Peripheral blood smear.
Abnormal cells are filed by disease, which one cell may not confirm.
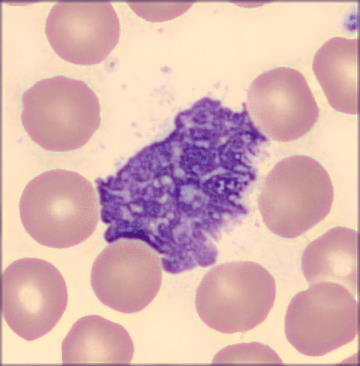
This is a lysed cell.